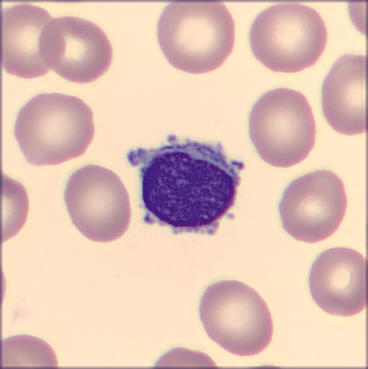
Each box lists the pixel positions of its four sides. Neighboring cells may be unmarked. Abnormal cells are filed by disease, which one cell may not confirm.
Peripheral blood smear.
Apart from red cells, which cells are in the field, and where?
Lymphocyte: left=137, top=134, right=241, bottom=237